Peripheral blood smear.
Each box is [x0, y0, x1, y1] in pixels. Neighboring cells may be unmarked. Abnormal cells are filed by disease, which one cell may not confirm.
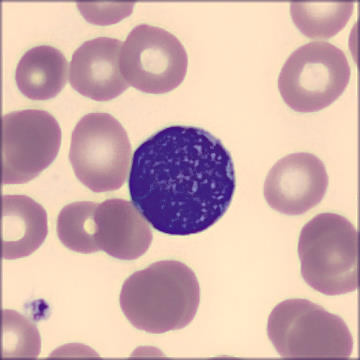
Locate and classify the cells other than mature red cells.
Undifferentiated blast: [127, 121, 238, 236]